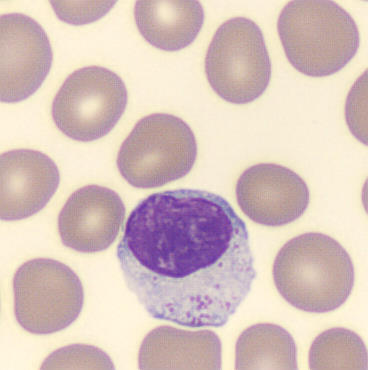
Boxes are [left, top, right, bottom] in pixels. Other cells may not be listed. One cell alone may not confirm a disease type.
Stained blood film.
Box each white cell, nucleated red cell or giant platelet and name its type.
Large granular lymphocyte: [115, 182, 258, 331]